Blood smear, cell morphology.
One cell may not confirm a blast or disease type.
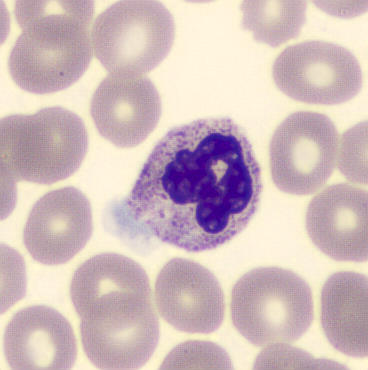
Classified as a neutrophil.